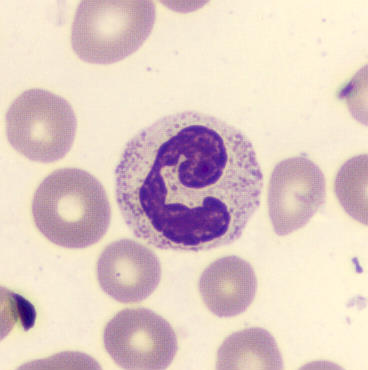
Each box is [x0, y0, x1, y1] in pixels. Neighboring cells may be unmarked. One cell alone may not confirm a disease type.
Blood smear, cell morphology.
Neutrophil: [113, 106, 263, 254]